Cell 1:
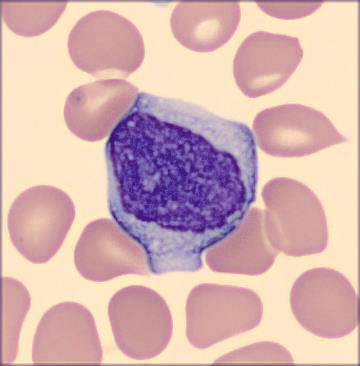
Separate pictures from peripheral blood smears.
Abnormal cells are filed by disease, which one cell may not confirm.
Marginal zone lymphoma cell.
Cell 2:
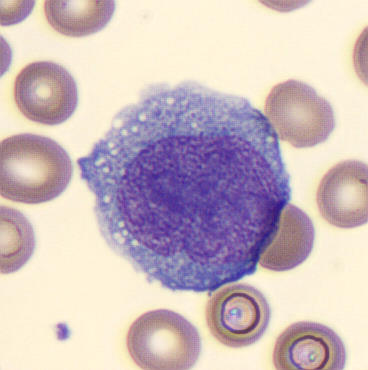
Monoblast.
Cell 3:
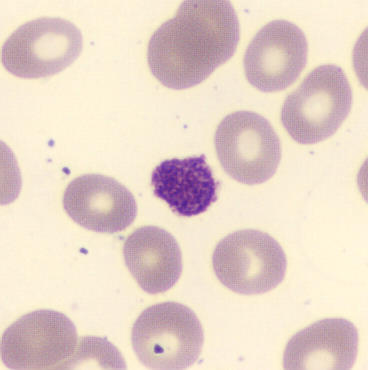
Giant platelet.
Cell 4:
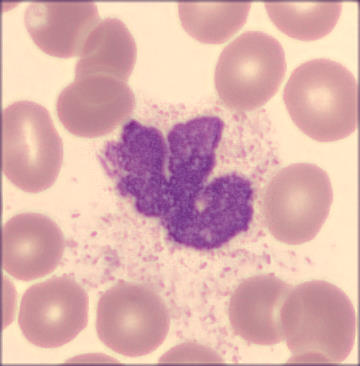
Lysed cell.
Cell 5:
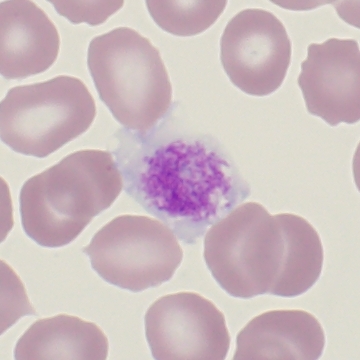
Giant platelet.
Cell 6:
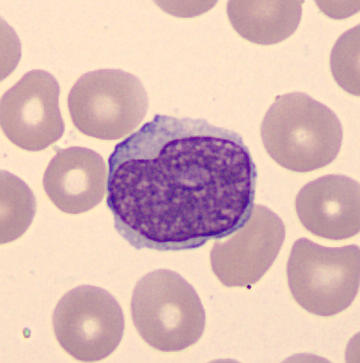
Monocyte.